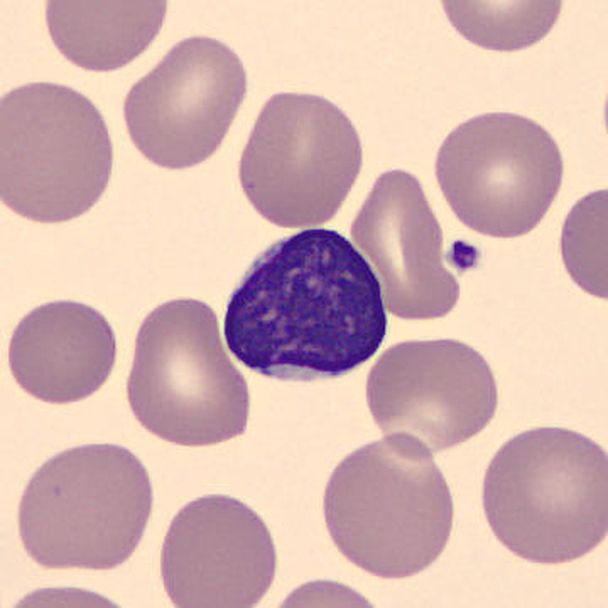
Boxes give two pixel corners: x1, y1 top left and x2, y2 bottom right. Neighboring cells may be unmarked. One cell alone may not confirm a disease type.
Stained blood film.
x1=221 y1=225 x2=389 y2=384: chronic lymphocytic leukemia cell